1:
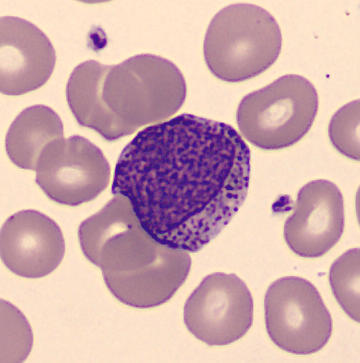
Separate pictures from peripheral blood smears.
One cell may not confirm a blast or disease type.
Myelocyte.
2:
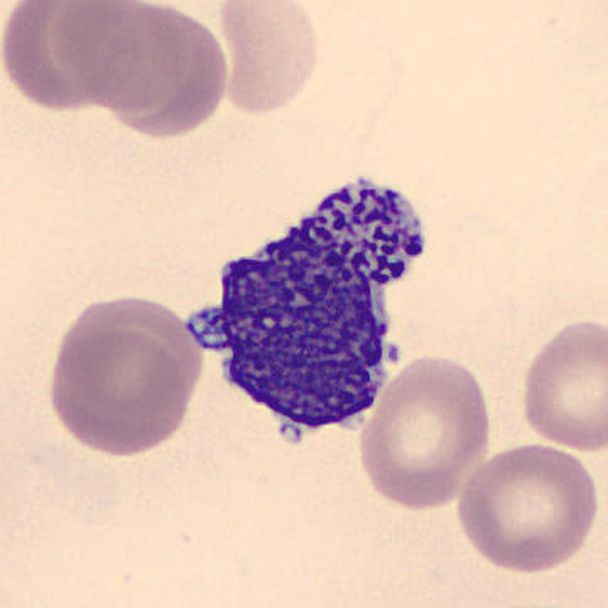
Large granular lymphocyte.
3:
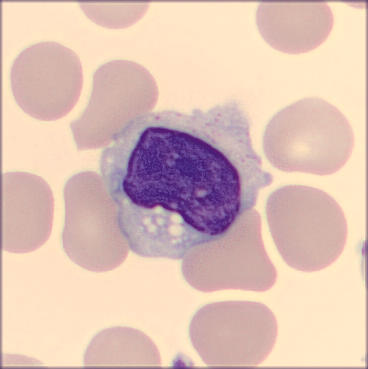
Large granular lymphocyte.
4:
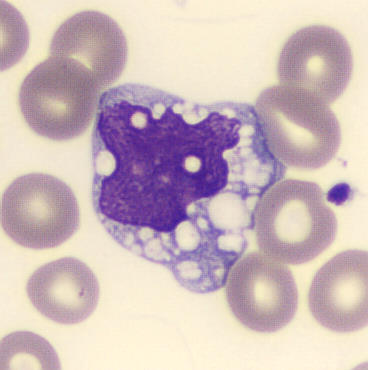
Monocyte.
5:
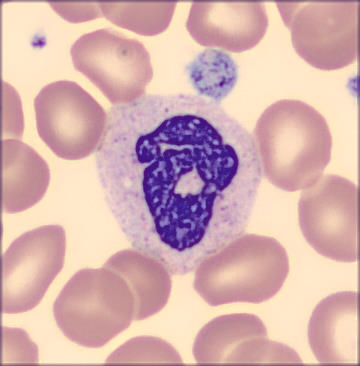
Neutrophil.
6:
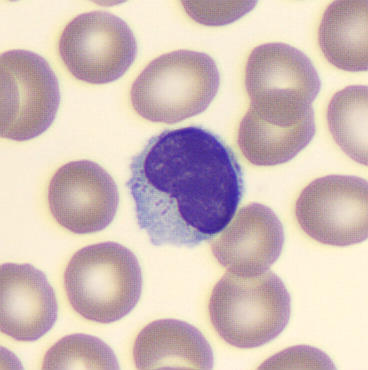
Large granular lymphocyte.
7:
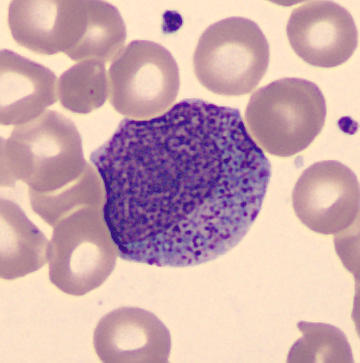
Promyelocyte.
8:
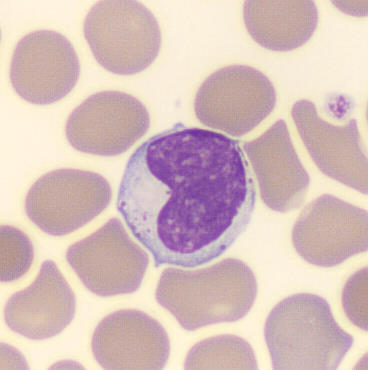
Large granular lymphocyte.